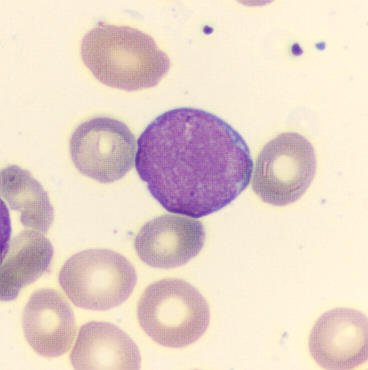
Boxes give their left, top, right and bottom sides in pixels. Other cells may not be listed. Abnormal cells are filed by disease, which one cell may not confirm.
Blood smear, cell morphology.
Lymphoblast: left=133, top=102, right=255, bottom=221